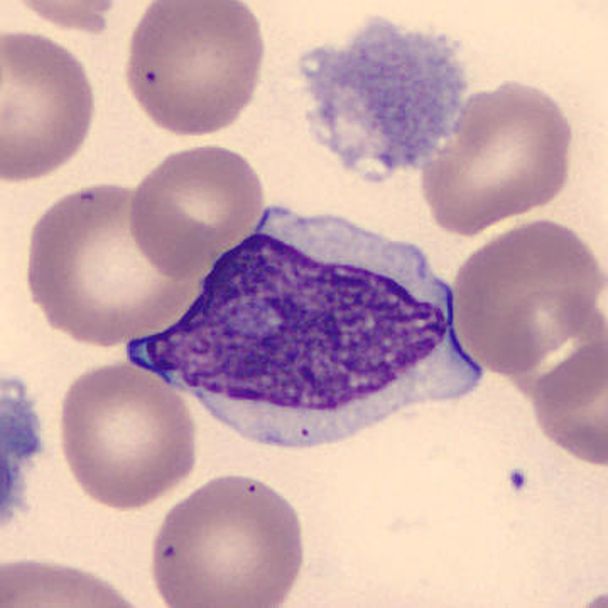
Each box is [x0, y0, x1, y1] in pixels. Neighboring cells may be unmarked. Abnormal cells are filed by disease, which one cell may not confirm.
Peripheral blood smear.
[130, 202, 475, 453]: myeloblast